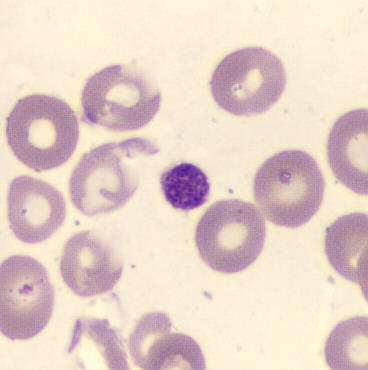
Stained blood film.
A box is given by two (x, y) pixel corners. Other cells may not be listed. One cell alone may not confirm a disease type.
(157, 162)-(211, 212): giant platelet